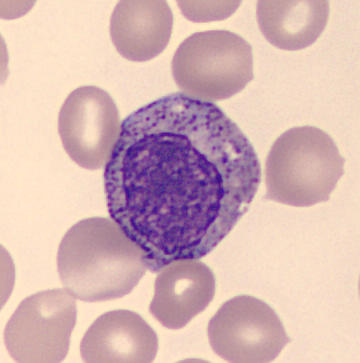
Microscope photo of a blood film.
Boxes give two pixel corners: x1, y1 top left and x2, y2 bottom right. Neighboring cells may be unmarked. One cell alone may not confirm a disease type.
Myelocyte: x1=100 y1=90 x2=260 y2=274